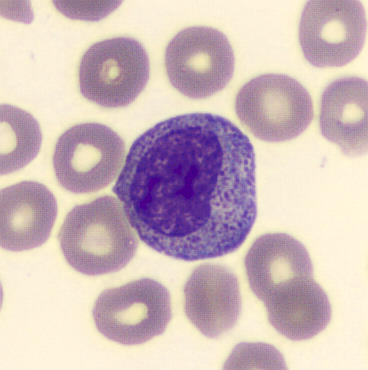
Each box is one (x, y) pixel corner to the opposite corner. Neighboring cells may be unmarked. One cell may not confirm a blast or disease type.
Stained blood film.
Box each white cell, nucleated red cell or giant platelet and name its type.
Myelocyte: (113, 109) to (262, 263)